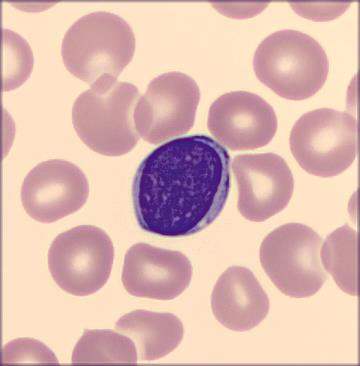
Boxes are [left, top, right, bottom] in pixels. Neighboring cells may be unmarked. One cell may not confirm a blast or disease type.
Stained blood film.
Lymphocyte: [130, 134, 232, 238]